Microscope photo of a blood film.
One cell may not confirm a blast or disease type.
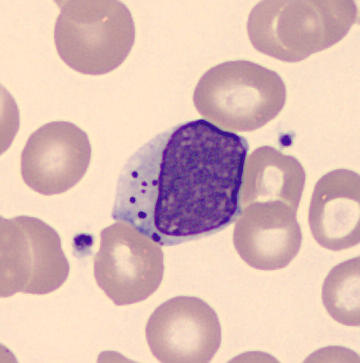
Large granular lymphocyte.